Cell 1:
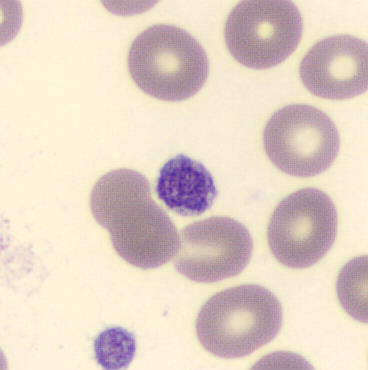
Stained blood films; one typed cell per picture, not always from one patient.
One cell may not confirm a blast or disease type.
Giant platelet.
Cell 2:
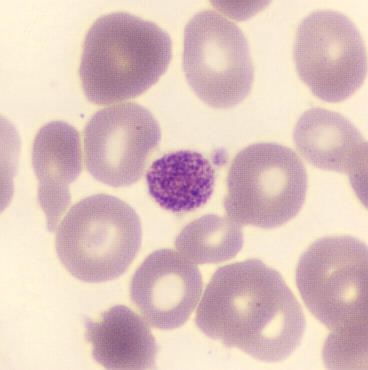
Giant platelet.
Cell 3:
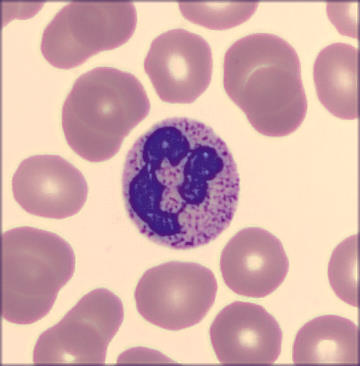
Neutrophil.
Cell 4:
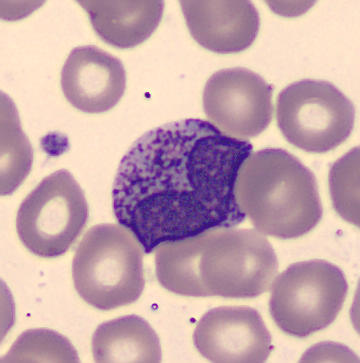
Metamyelocyte.